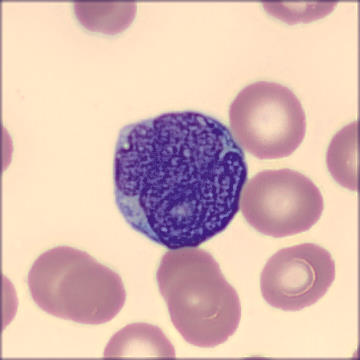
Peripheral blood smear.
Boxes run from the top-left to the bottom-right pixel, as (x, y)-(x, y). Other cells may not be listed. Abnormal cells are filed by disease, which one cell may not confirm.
(111, 104)-(248, 252): undifferentiated blast